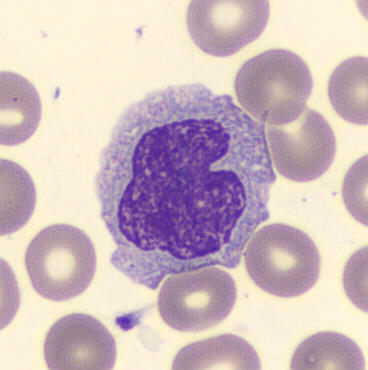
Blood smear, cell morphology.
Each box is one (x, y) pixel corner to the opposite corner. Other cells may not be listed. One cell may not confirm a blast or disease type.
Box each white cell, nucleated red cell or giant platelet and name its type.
Monocyte: (93, 79) to (277, 284)